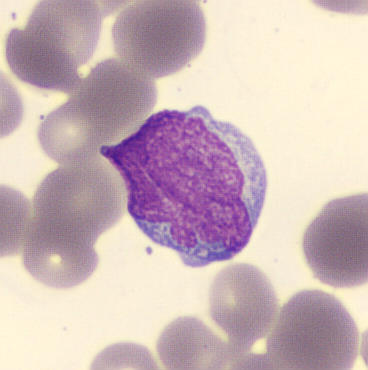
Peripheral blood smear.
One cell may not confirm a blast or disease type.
The cell is an undifferentiated blast.